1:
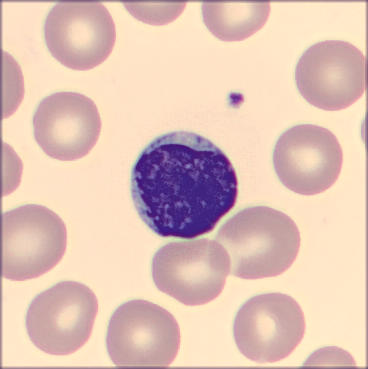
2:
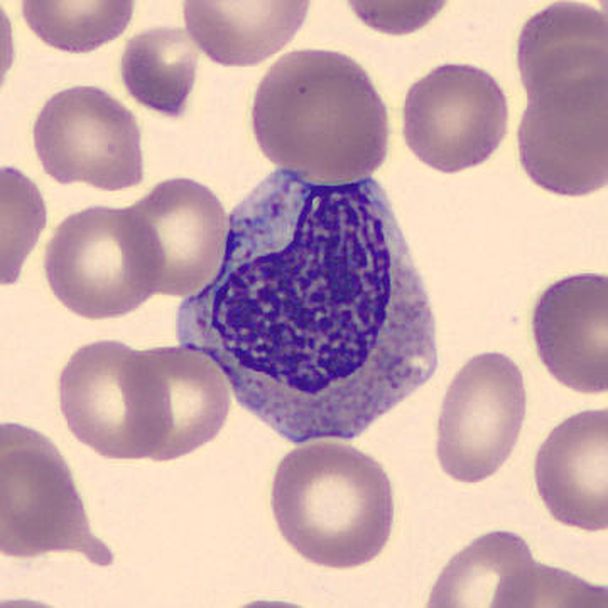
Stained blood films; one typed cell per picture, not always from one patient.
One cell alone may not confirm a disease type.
1: chronic lymphocytic leukemia cell
2: metamyelocyte